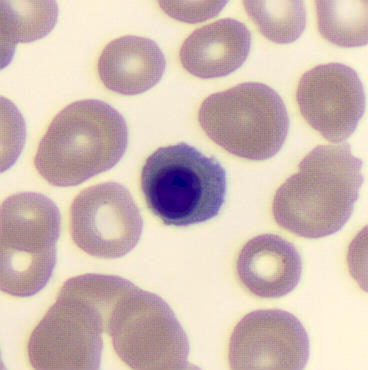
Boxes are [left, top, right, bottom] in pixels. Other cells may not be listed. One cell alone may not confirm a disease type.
Peripheral blood smear.
Erythroblast: [138, 140, 232, 229]